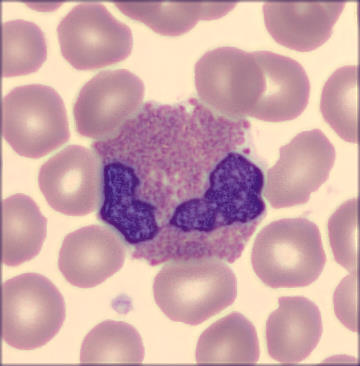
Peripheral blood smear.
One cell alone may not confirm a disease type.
Cell type: eosinophil.